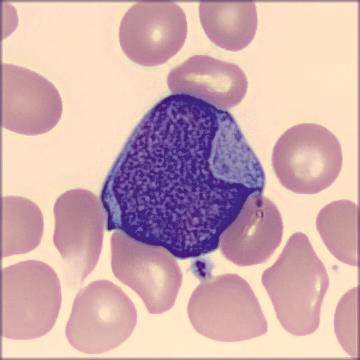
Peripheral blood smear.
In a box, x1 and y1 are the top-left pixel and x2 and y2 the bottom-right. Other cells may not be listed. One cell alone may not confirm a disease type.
Myeloblast: x1=99 y1=91 x2=267 y2=259